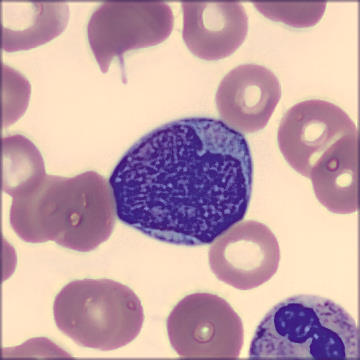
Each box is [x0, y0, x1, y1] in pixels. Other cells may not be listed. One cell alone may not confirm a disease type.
Peripheral blood smear.
[107, 114, 257, 249]: myeloblast